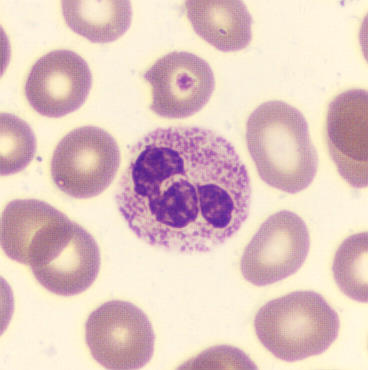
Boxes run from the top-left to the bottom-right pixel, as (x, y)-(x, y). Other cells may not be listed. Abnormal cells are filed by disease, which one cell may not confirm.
Stained blood film.
Neutrophil: (111, 122)-(254, 259)